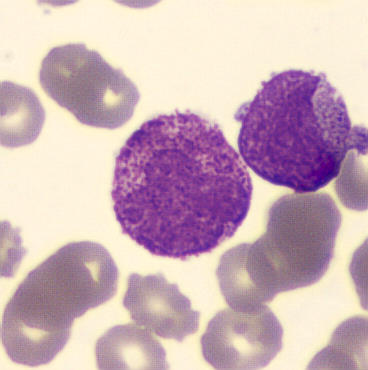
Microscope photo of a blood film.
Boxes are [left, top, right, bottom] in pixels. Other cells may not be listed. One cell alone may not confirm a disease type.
[106, 107, 253, 261]: acute promyelocytic leukemia (AML-M3) cell
[214, 46, 345, 203]: acute promyelocytic leukemia (AML-M3) cell